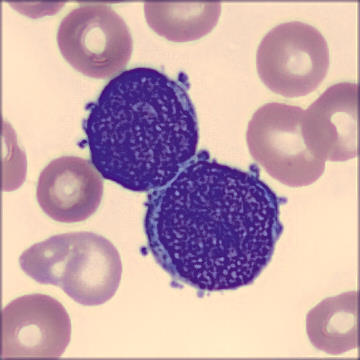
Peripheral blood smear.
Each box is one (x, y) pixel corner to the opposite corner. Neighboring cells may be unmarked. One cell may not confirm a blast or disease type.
(80, 65) to (200, 193): undifferentiated blast
(140, 151) to (283, 293): undifferentiated blast